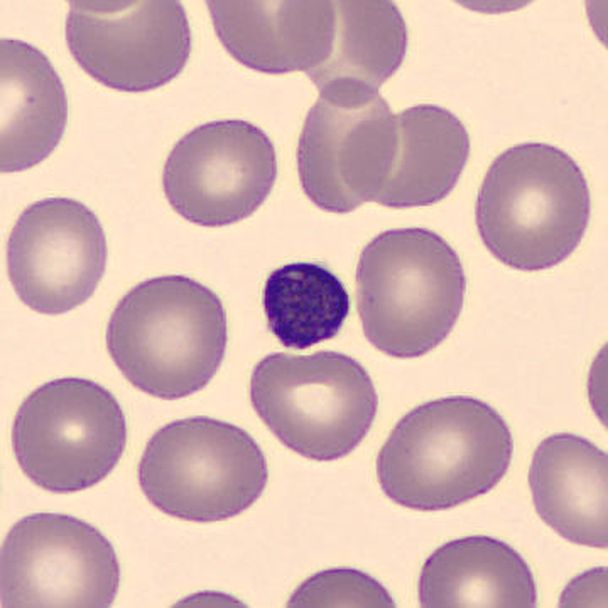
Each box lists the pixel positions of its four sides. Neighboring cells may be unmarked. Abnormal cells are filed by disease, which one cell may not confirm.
Microscope photo of a blood film.
left=259, top=259, right=354, bottom=350: giant platelet